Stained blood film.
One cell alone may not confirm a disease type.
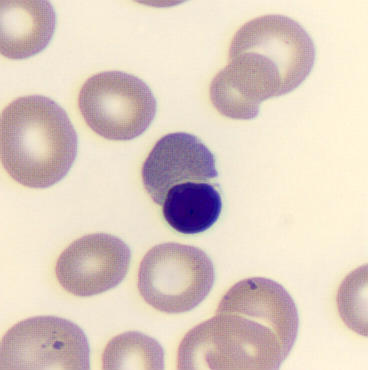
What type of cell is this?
Erythroblast.